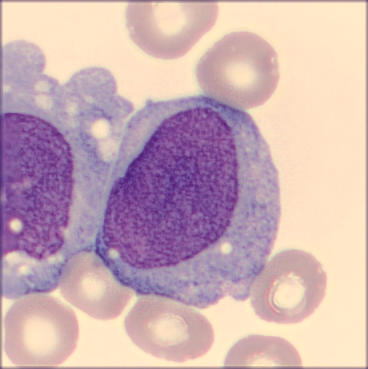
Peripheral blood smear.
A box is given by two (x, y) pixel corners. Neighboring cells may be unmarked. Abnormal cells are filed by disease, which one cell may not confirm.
(91, 92)-(278, 308): monoblast